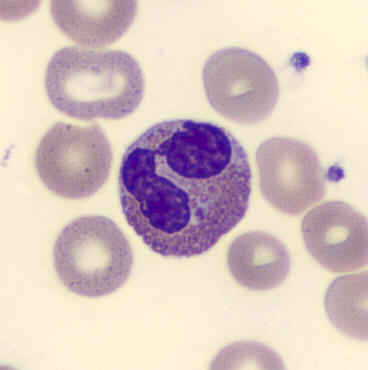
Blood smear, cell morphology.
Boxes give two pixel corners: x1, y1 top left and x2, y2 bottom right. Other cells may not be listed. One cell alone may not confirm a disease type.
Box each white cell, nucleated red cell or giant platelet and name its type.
Eosinophil: x1=113 y1=116 x2=254 y2=261